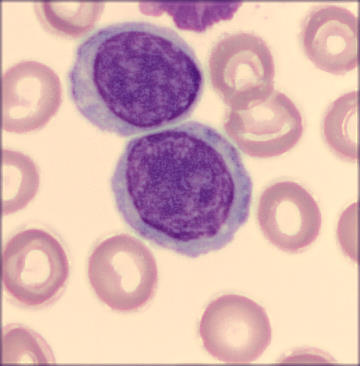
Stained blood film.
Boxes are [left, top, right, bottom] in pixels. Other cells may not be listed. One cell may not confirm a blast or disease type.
Chronic lymphocytic leukemia cell: [66, 20, 204, 138]
Chronic lymphocytic leukemia cell: [109, 120, 253, 259]
Chronic lymphocytic leukemia cell: [135, 1, 252, 33]
3 cells are marked: chronic lymphocytic leukemia cell (3).